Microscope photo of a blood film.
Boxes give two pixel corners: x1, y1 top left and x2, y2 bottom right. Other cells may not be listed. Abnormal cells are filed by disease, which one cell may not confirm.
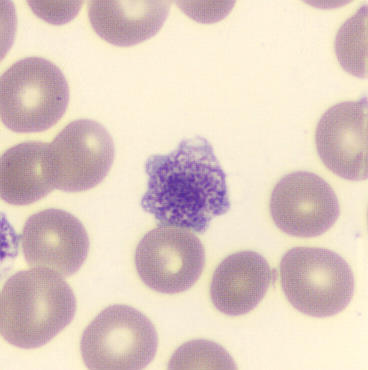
x1=140 y1=133 x2=231 y2=233: giant platelet